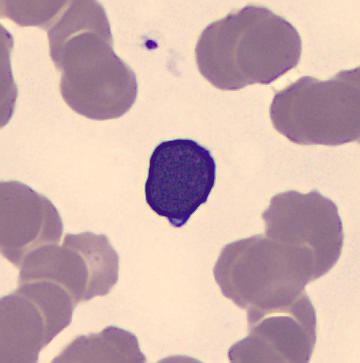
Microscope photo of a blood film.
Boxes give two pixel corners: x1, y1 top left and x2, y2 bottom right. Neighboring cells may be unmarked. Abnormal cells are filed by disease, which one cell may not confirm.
x1=127 y1=114 x2=201 y2=206: hyperbasophilic/activated lymphocyte